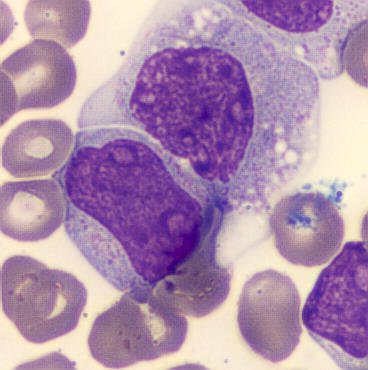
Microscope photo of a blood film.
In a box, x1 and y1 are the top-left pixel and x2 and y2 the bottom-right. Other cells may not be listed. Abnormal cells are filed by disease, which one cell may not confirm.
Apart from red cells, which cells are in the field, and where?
Monoblast: x1=46 y1=150 x2=196 y2=290
Monoblast: x1=90 y1=10 x2=360 y2=329